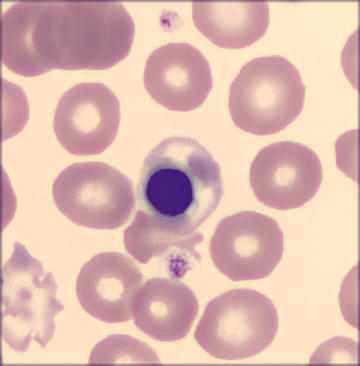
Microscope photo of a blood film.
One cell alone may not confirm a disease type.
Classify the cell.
This is an erythroblast.